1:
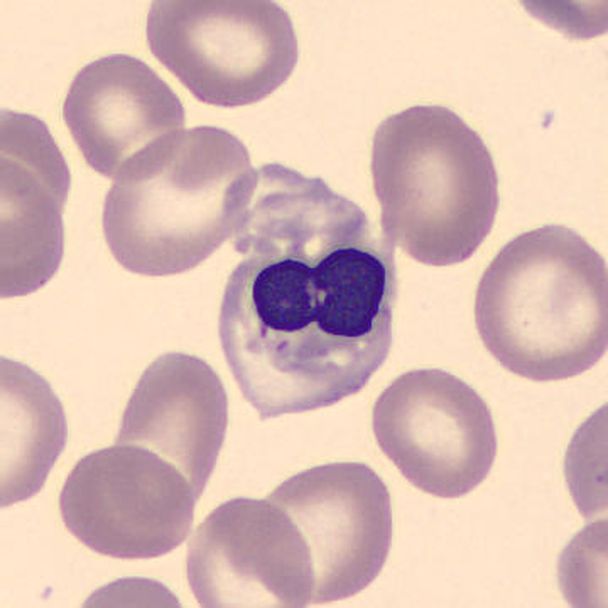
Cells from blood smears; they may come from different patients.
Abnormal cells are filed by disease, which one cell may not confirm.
Erythroblast.
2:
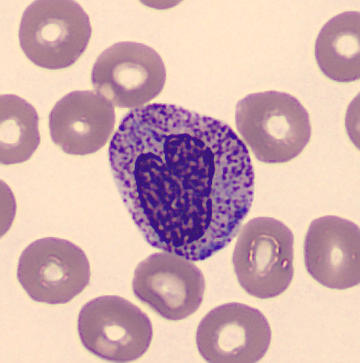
Metamyelocyte.
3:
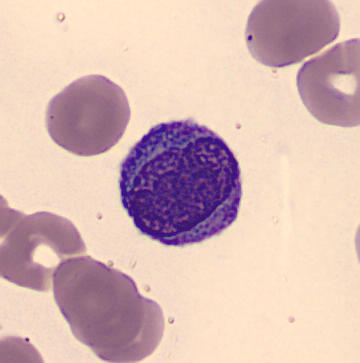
Monoblast.